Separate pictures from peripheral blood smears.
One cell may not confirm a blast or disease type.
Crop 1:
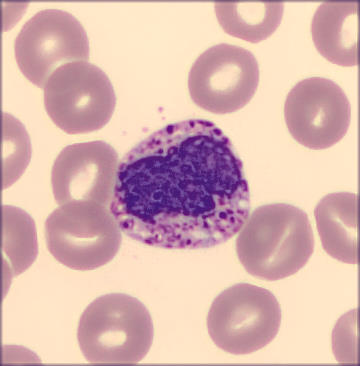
Basophil.
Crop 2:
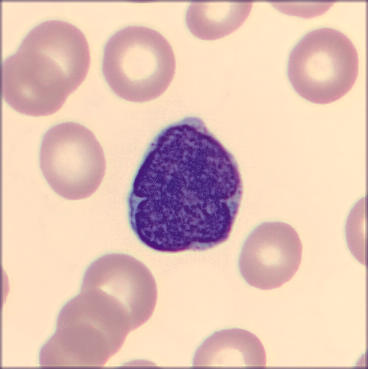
Lymphoblast.